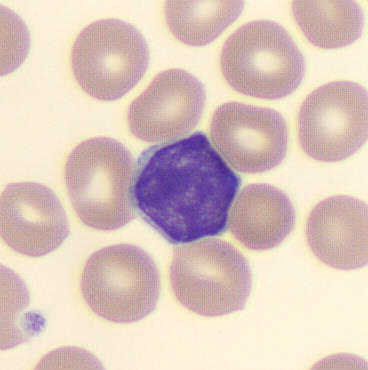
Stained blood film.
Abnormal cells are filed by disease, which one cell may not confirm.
Classified as a chronic lymphocytic leukemia cell.